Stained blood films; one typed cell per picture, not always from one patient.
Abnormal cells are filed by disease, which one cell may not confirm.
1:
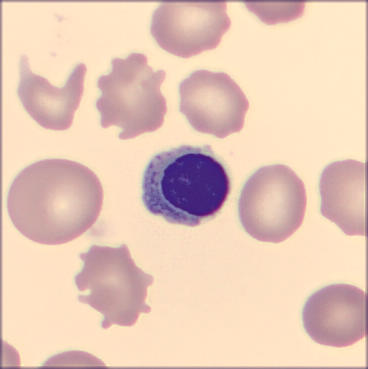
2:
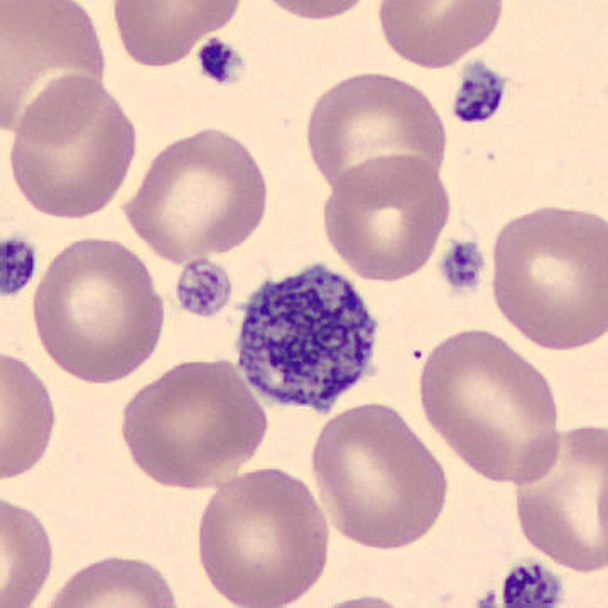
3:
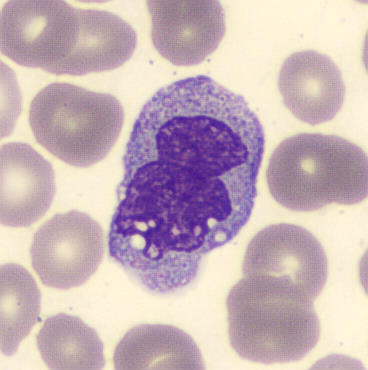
1: erythroblast
2: giant platelet
3: monocyte